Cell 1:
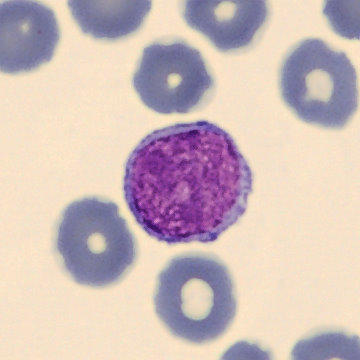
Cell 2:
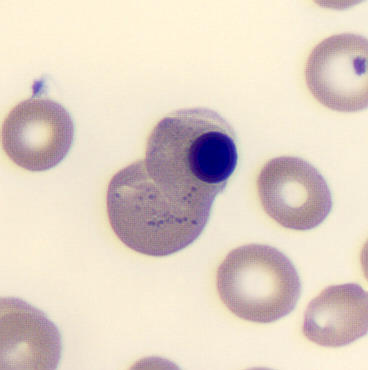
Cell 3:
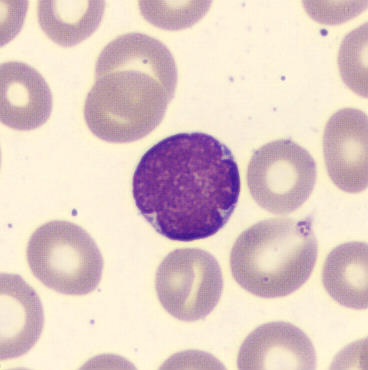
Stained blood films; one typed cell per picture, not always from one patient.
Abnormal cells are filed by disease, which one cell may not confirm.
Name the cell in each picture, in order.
Cell 1: chronic lymphocytic leukemia cell
Cell 2: erythroblast
Cell 3: mantle cell lymphoma cell